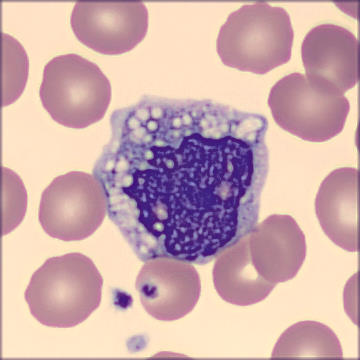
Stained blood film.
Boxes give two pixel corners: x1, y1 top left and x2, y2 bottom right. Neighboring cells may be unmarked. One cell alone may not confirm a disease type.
Monocyte: x1=91 y1=93 x2=271 y2=267